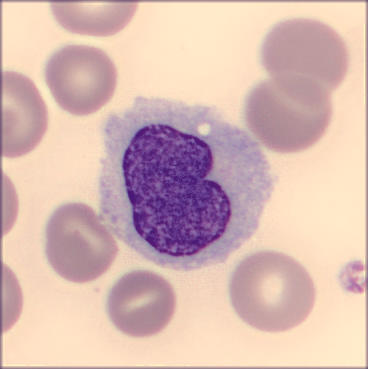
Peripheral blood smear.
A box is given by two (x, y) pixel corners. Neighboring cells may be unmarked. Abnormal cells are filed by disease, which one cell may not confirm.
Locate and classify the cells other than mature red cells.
Monocyte: (96, 97)-(269, 273)